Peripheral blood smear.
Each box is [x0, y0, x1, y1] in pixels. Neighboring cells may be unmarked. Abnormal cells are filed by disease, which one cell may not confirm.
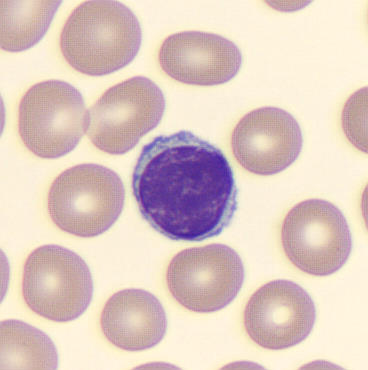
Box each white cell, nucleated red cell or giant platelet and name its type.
Chronic lymphocytic leukemia cell: [129, 127, 240, 242]